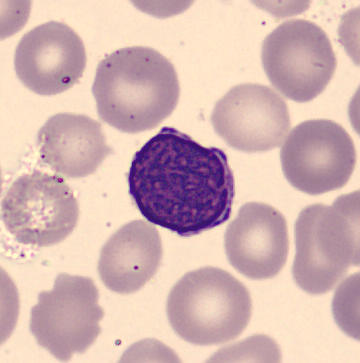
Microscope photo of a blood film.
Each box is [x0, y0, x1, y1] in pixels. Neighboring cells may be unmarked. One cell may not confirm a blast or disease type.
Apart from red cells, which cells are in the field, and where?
Sézary cell: [126, 125, 236, 237]